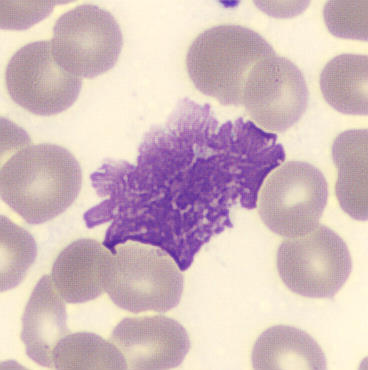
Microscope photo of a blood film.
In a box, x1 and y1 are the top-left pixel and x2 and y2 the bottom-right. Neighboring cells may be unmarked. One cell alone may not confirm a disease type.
Lysed cell: x1=86 y1=101 x2=283 y2=277